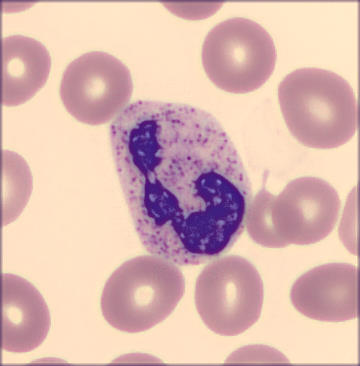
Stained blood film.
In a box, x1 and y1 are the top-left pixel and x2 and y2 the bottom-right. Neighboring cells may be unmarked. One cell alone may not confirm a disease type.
Neutrophil: x1=109 y1=100 x2=251 y2=267